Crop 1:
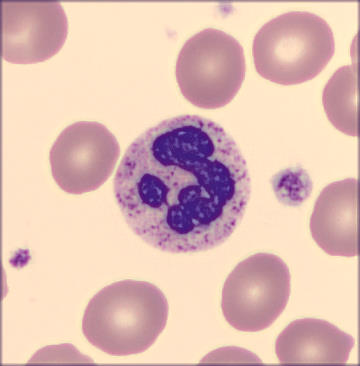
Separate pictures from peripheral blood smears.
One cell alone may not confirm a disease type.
Neutrophil.
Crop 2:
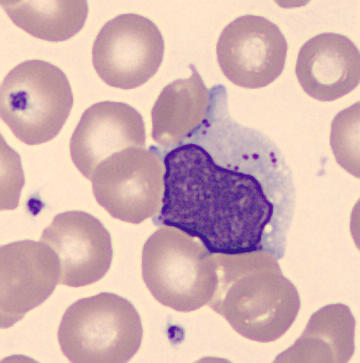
Large granular lymphocyte.